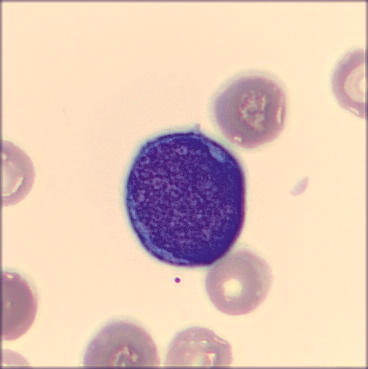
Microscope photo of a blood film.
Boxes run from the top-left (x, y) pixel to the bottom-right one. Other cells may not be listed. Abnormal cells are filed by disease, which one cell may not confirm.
Lymphoblast: (120, 125) to (248, 269)